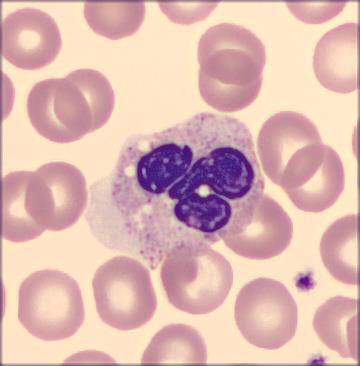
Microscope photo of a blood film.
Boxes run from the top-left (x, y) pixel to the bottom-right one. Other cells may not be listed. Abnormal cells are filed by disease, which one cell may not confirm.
Neutrophil: (110, 110) to (261, 270)